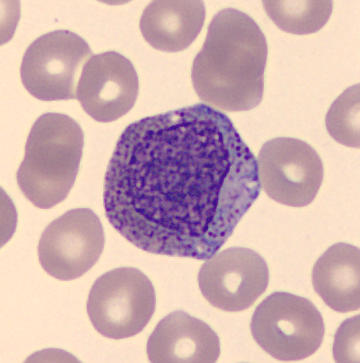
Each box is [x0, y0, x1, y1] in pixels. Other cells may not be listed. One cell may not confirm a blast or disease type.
Blood smear, cell morphology.
[101, 103, 260, 260]: myelocyte